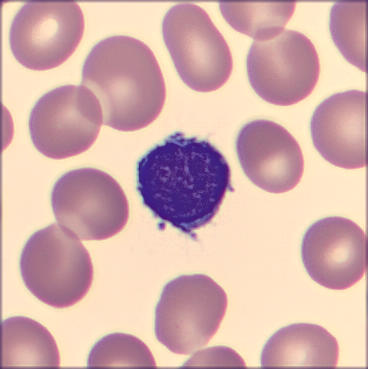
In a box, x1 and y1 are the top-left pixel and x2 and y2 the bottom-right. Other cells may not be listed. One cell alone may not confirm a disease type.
Stained blood film.
Lymphocyte: x1=133 y1=128 x2=230 y2=233